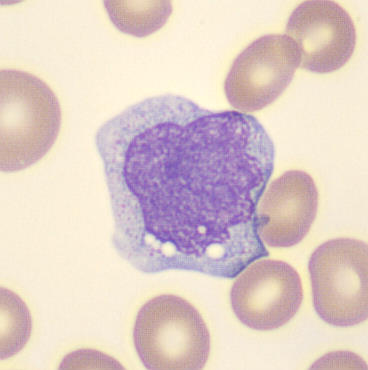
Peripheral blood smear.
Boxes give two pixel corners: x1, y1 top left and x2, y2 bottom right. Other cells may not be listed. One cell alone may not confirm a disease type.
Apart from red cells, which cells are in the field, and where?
Monocyte: x1=96 y1=88 x2=279 y2=282